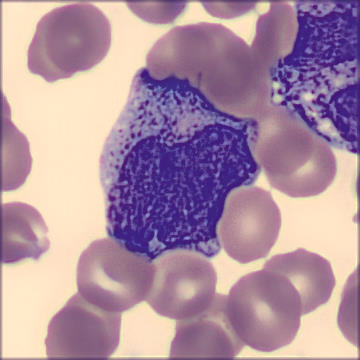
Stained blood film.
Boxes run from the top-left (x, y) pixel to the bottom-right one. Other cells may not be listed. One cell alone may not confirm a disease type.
Acute promyelocytic leukemia (AML-M3) cell: (96, 44) to (262, 265)